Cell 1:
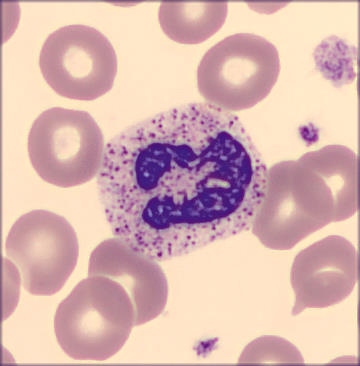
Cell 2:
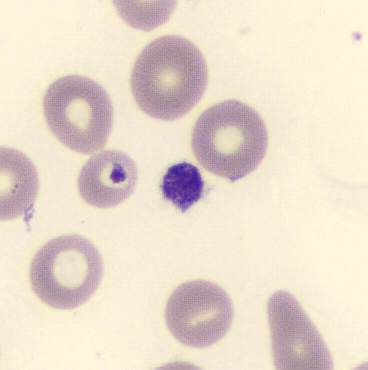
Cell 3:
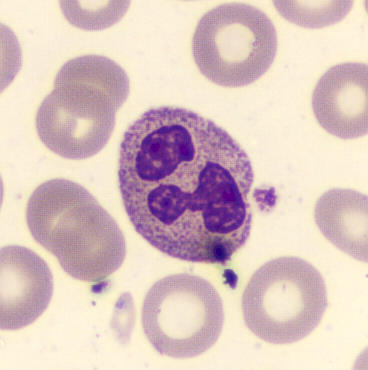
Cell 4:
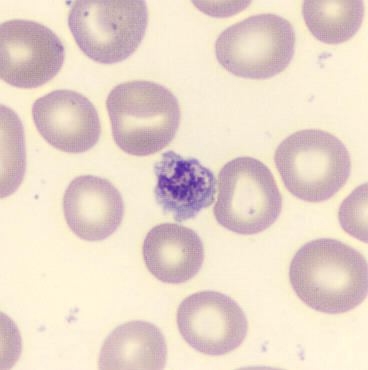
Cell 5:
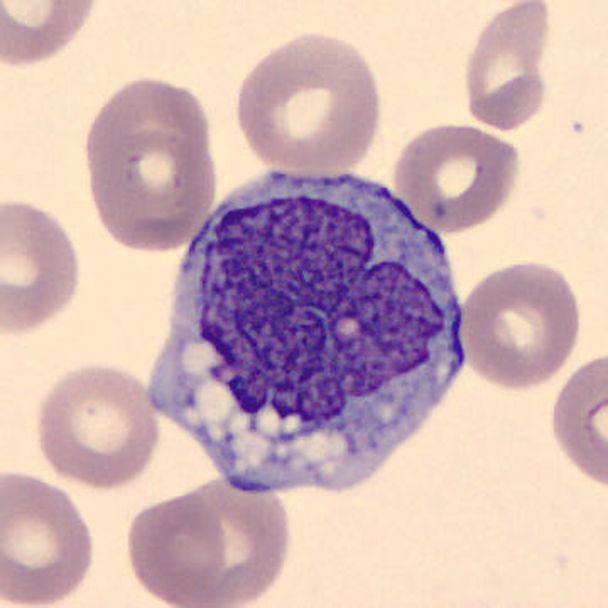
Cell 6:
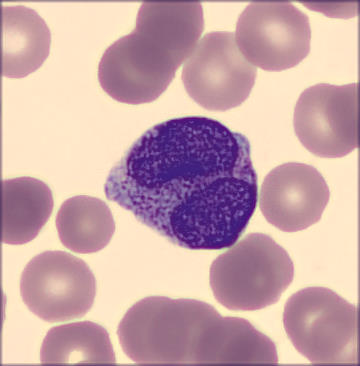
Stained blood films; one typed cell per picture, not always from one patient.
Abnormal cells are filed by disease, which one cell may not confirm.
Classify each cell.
Cell 1: neutrophil
Cell 2: giant platelet
Cell 3: neutrophil
Cell 4: giant platelet
Cell 5: monocyte
Cell 6: acute promyelocytic leukemia (AML-M3) cell